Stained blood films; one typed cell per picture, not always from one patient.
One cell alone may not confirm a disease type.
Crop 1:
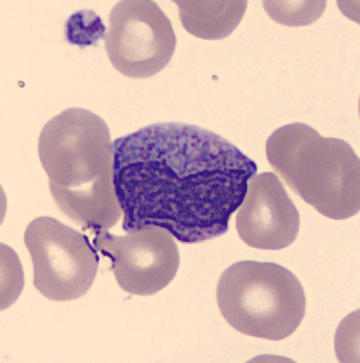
Metamyelocyte.
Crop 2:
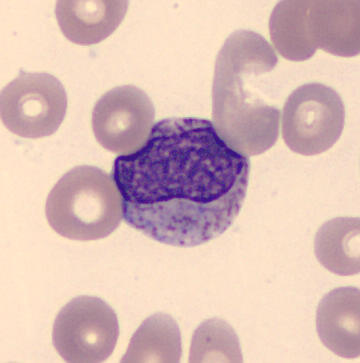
Myelocyte.
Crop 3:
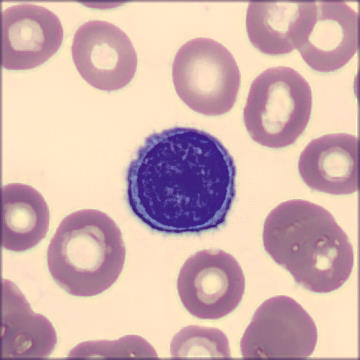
Lymphocyte.
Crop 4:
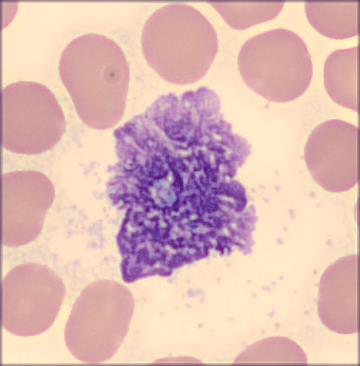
Lysed cell.
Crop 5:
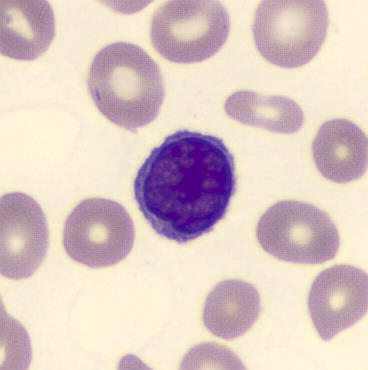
Lymphocyte.
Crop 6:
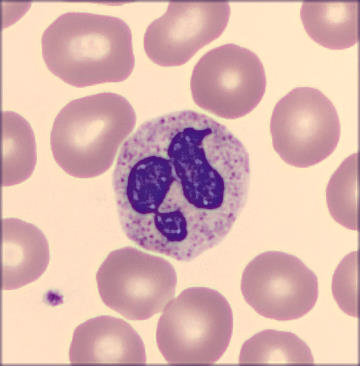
Neutrophil.